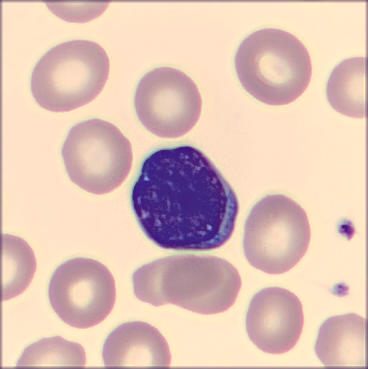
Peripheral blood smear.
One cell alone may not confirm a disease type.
This is a chronic lymphocytic leukemia cell.